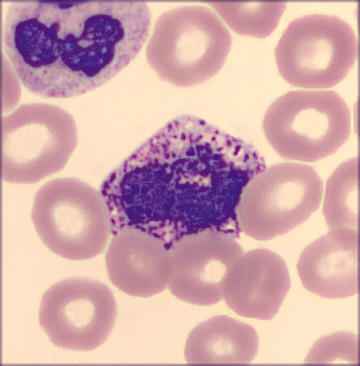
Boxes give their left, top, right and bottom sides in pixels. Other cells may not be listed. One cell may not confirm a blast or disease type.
Peripheral blood smear.
left=0, top=0, right=153, bottom=83: acute promyelocytic leukemia (AML-M3) cell
left=99, top=113, right=259, bottom=244: basophil